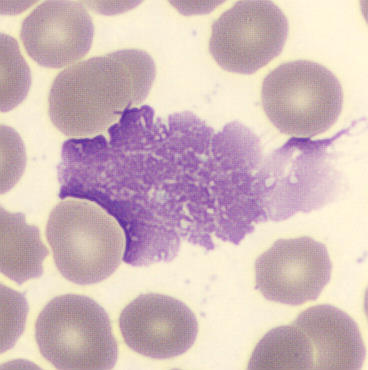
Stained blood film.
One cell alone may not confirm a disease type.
Classified as a lysed cell.